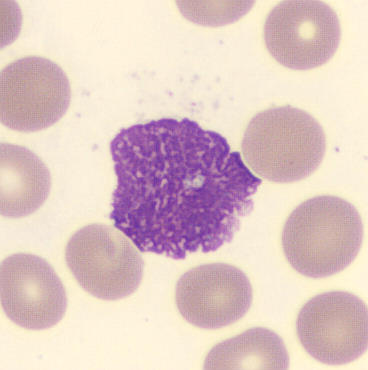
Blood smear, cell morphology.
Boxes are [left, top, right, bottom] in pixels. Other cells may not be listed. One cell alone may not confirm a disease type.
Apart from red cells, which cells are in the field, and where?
Lysed cell: [106, 115, 259, 262]